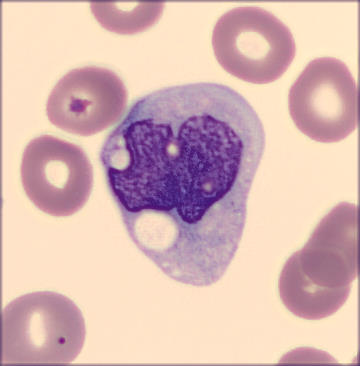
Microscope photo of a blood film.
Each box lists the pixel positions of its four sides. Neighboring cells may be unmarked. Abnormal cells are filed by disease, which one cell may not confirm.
Monocyte: left=100, top=81, right=264, bottom=289